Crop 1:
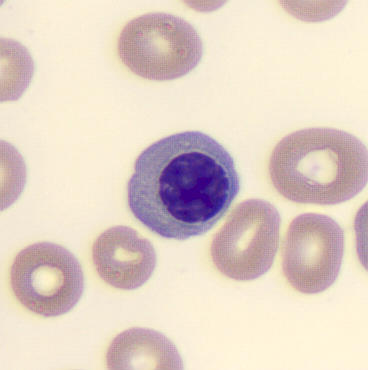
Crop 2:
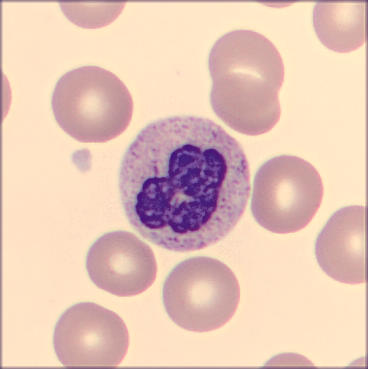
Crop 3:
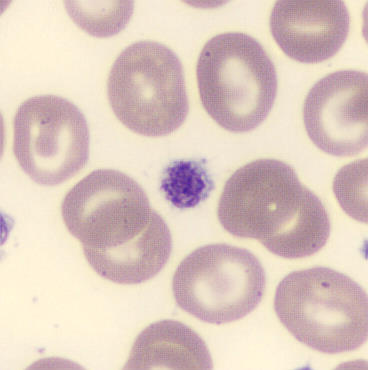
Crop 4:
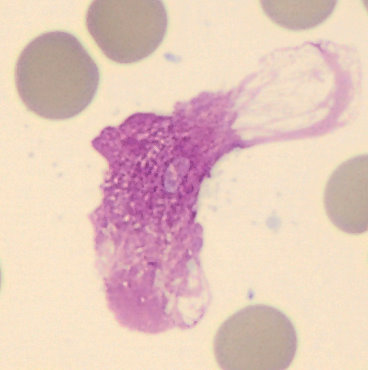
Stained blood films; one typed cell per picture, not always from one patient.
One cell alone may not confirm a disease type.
Crop 1: erythroblast
Crop 2: neutrophil
Crop 3: giant platelet
Crop 4: lysed cell